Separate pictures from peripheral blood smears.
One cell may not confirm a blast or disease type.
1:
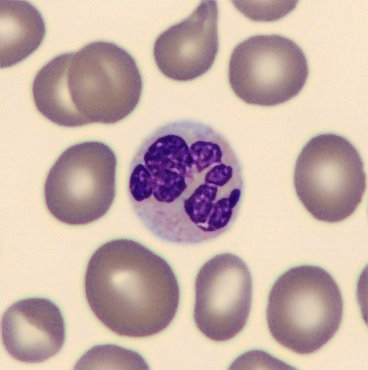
Neutrophil.
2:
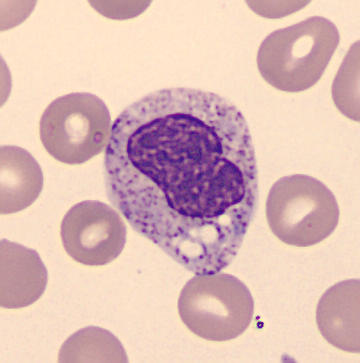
Metamyelocyte.
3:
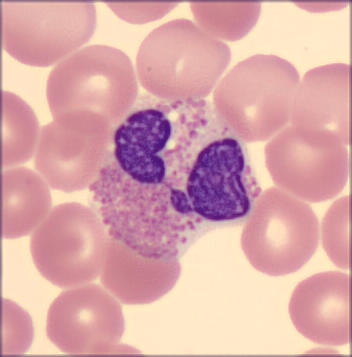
Eosinophil.
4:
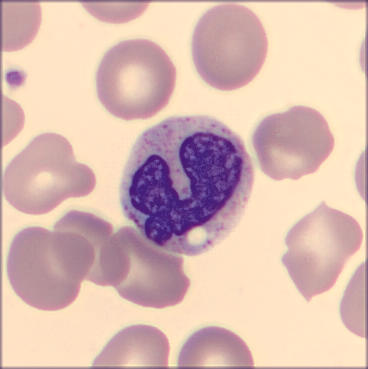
Neutrophil.